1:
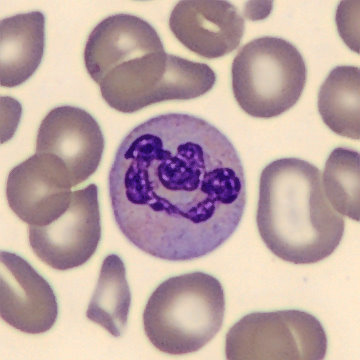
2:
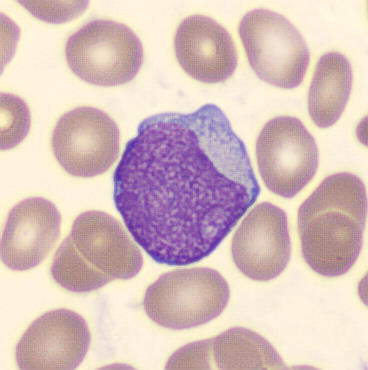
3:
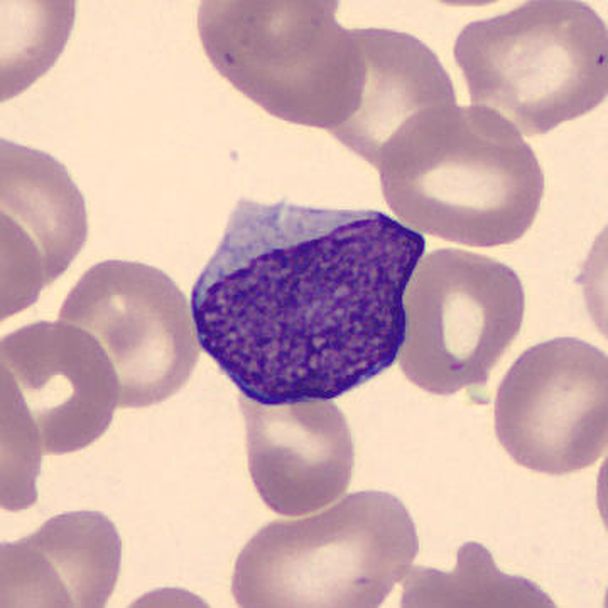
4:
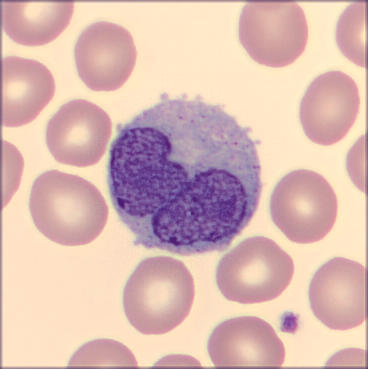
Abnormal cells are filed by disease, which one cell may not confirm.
Separate pictures from peripheral blood smears.
1: neutrophil
2: myeloblast
3: myeloblast
4: monocyte